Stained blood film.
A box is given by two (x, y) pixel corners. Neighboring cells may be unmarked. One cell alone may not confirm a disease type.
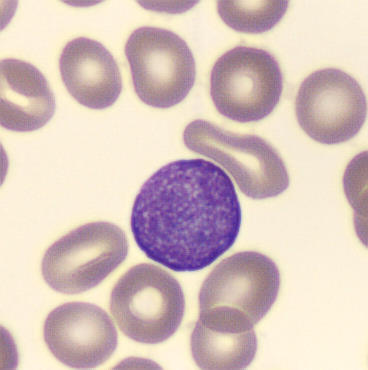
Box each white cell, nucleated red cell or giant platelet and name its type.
Undifferentiated blast: (128, 155)-(243, 274)